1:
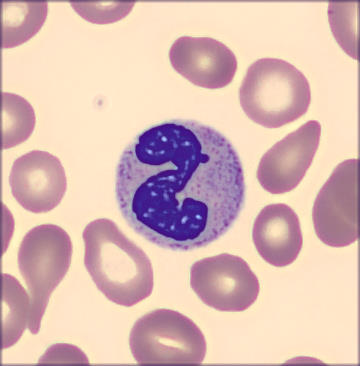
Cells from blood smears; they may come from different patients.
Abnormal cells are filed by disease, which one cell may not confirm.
Neutrophil.
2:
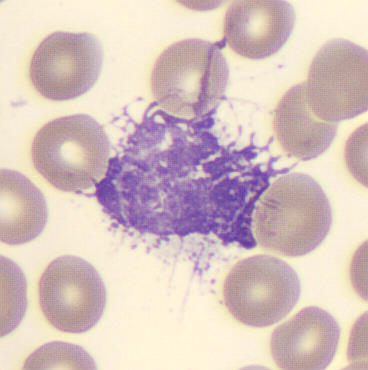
Lysed cell.